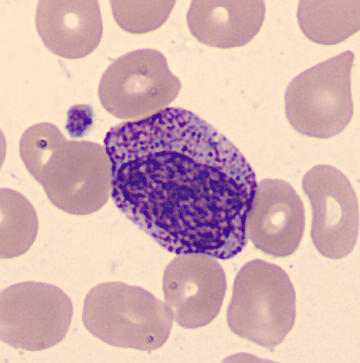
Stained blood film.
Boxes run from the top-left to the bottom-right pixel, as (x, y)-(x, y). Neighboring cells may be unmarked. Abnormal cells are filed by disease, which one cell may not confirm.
Myelocyte: (104, 106)-(259, 260)